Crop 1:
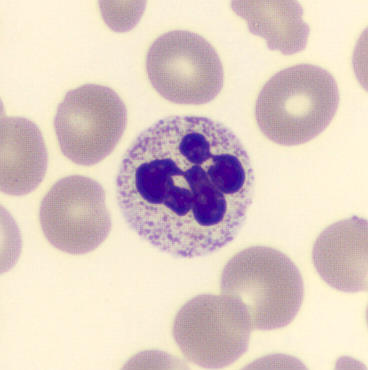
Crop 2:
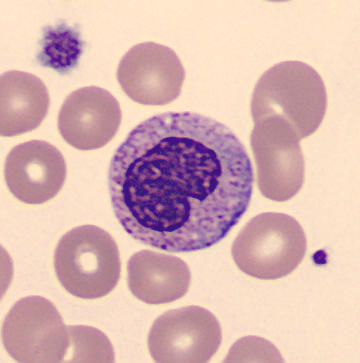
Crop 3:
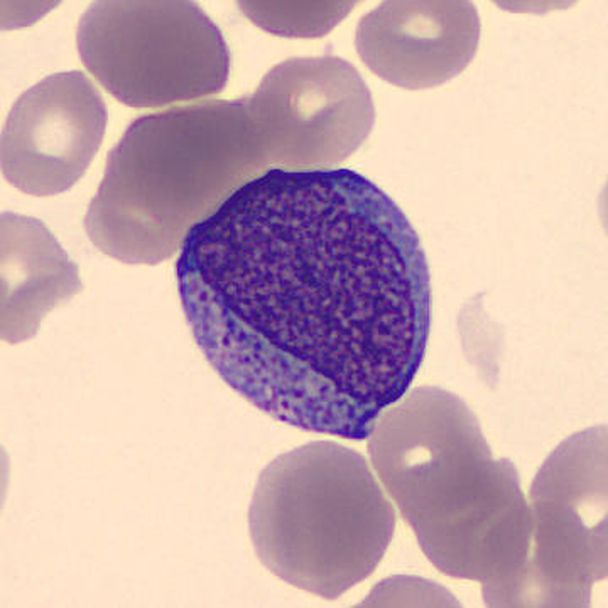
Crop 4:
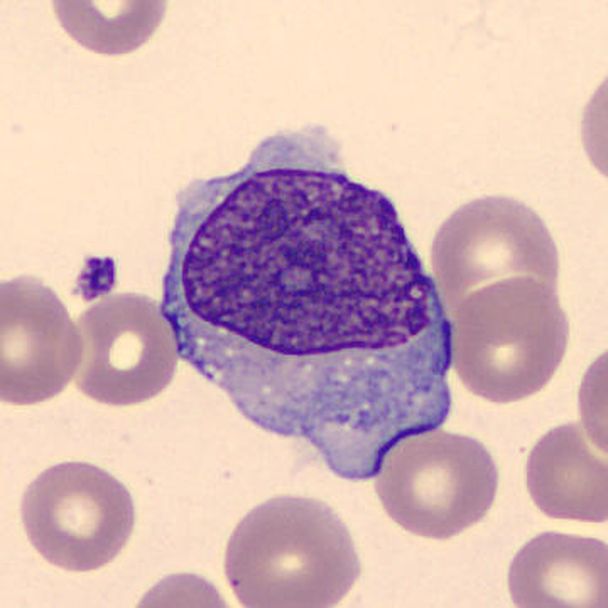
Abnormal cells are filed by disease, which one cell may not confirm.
Stained blood films; one typed cell per picture, not always from one patient.
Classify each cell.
Crop 1: neutrophil
Crop 2: metamyelocyte
Crop 3: promyelocyte
Crop 4: monoblast